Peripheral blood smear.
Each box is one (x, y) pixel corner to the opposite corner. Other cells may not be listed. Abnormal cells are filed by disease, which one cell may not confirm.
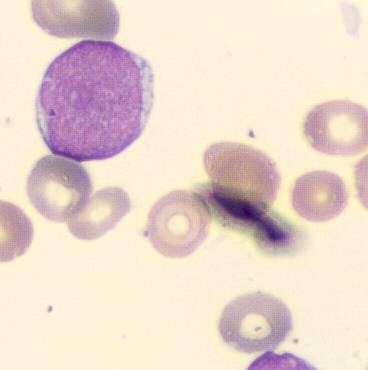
(34, 39) to (155, 164): lymphoblast